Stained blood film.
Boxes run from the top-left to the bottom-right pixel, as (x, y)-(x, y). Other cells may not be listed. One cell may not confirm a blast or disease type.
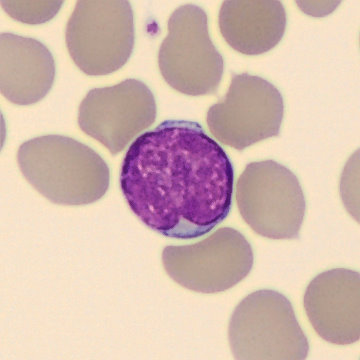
Chronic lymphocytic leukemia cell: (117, 116)-(236, 243)